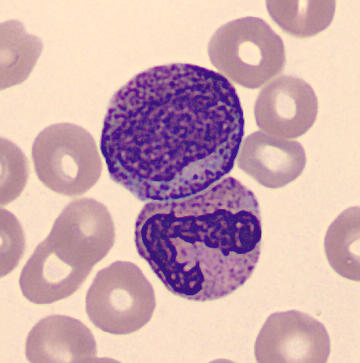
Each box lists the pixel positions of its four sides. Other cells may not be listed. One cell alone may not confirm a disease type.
Blood smear, cell morphology.
Myelocyte: left=97, top=60, right=246, bottom=207